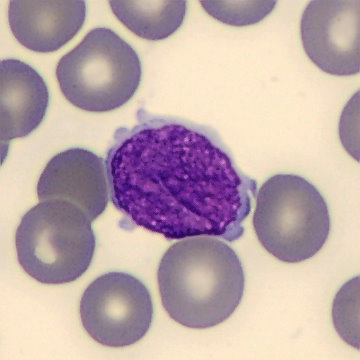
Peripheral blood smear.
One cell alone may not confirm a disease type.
This is a follicular lymphoma cell.